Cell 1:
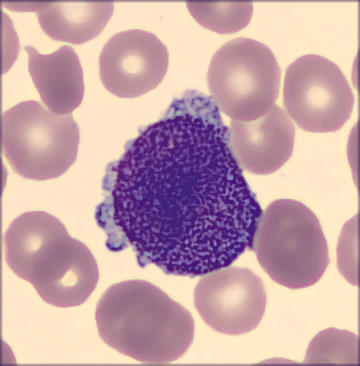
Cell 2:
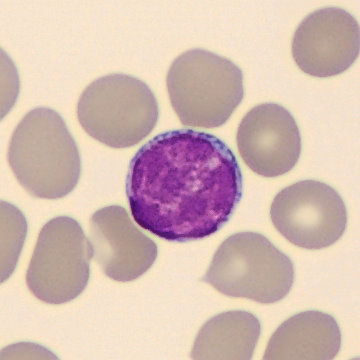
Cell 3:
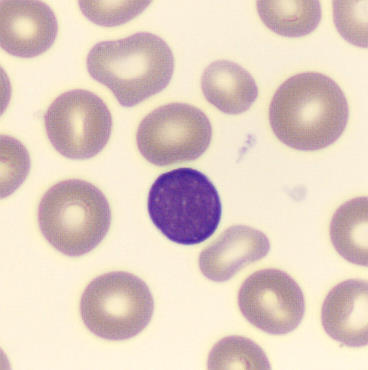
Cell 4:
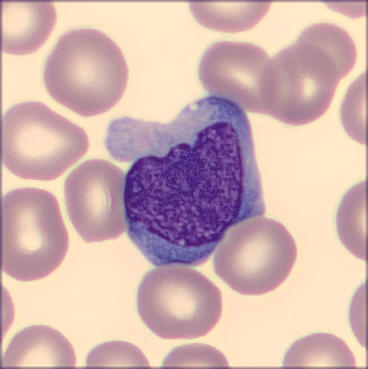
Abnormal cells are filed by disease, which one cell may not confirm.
Separate pictures from peripheral blood smears.
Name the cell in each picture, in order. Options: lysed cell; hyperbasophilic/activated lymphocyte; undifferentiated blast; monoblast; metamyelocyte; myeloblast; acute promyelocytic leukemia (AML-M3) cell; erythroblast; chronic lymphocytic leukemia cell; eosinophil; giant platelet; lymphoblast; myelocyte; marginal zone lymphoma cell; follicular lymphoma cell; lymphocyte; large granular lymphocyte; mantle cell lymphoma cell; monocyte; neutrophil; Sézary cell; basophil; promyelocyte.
Cell 1: acute promyelocytic leukemia (AML-M3) cell
Cell 2: chronic lymphocytic leukemia cell
Cell 3: follicular lymphoma cell
Cell 4: hyperbasophilic/activated lymphocyte